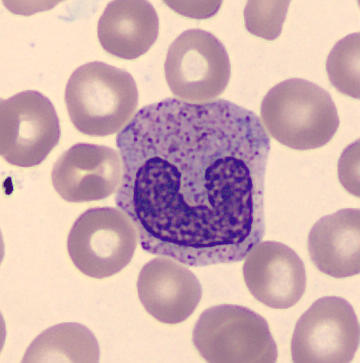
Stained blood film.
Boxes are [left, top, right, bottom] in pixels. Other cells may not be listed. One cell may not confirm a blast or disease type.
Metamyelocyte: [113, 95, 272, 268]